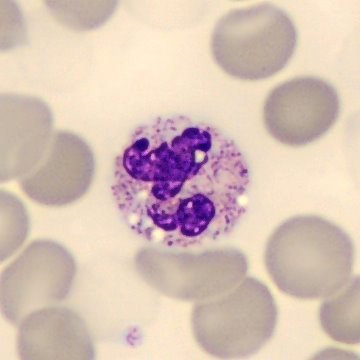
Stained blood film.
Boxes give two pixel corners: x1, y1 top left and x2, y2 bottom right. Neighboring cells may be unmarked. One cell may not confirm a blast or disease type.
Neutrophil: x1=107 y1=111 x2=253 y2=254